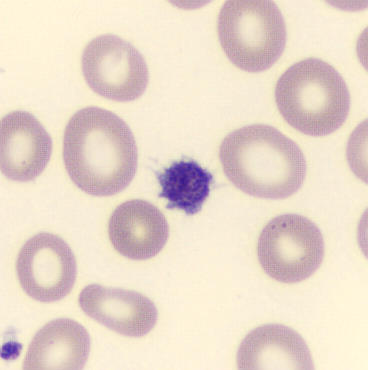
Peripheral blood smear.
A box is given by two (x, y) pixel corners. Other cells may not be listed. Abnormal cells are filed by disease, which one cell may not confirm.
(155, 156)-(214, 215): giant platelet